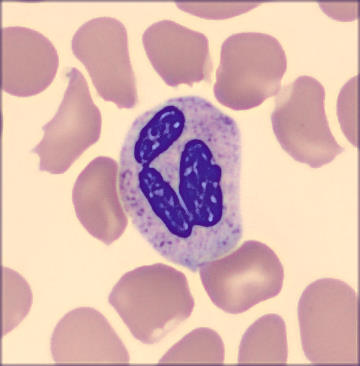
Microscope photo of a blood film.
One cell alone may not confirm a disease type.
Classified as a neutrophil.